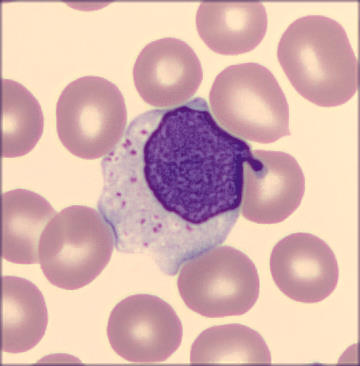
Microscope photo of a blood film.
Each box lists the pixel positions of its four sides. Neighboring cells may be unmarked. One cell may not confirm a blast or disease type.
left=96, top=98, right=248, bottom=276: large granular lymphocyte